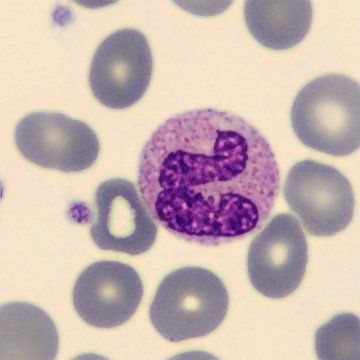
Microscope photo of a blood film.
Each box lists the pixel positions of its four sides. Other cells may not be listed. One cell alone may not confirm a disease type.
left=135, top=104, right=281, bottom=247: neutrophil